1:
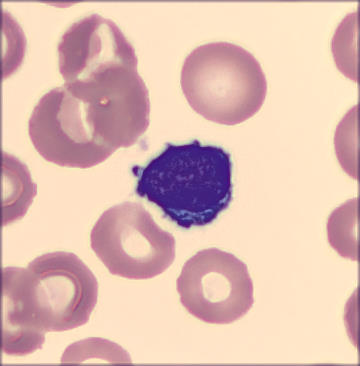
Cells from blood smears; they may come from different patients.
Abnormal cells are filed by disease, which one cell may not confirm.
Lymphocyte.
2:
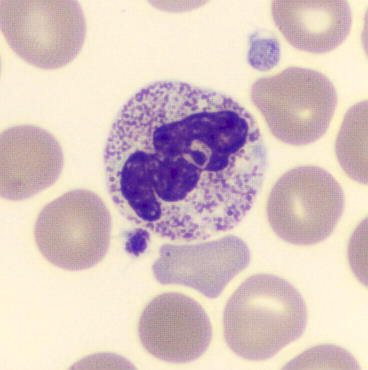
Neutrophil.
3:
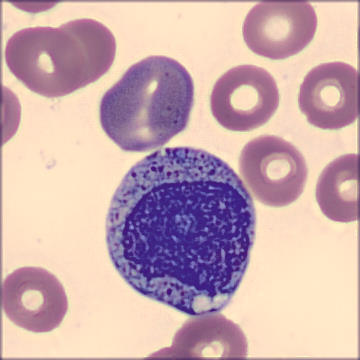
Acute promyelocytic leukemia (AML-M3) cell.
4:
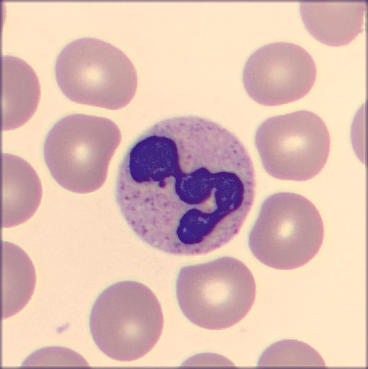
Neutrophil.